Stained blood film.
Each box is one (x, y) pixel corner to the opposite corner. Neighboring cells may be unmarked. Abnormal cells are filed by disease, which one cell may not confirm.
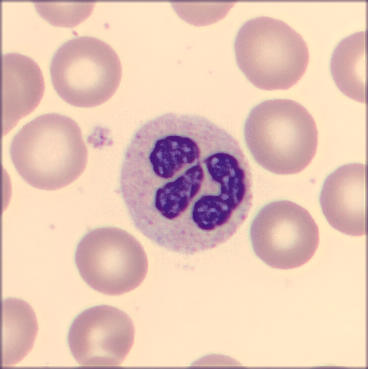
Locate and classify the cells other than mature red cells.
Neutrophil: (118, 110) to (254, 256)